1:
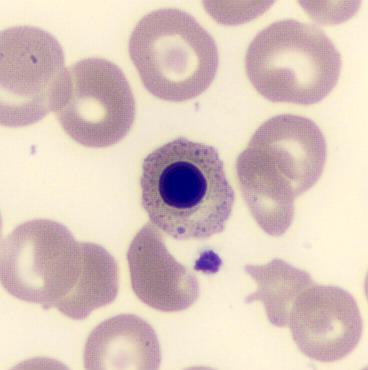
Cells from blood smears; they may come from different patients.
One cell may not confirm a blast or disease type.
Erythroblast.
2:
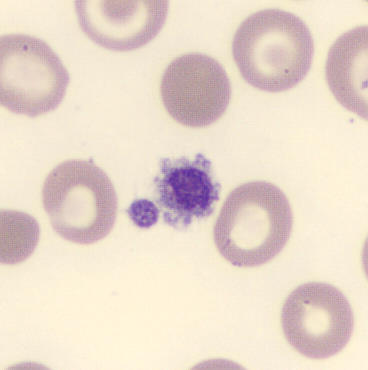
Giant platelet.